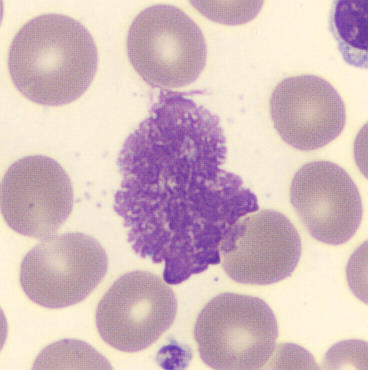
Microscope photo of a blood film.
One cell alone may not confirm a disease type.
The cell is a lysed cell.